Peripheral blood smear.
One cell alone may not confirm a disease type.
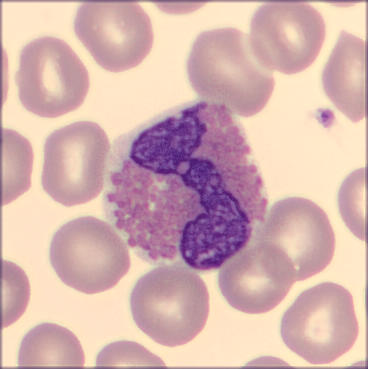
Classified as an eosinophil.